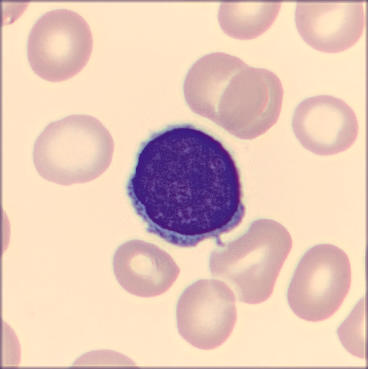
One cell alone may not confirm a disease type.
Blood smear, cell morphology.
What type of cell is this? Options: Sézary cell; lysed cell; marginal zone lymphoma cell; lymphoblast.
This is a Sézary cell.